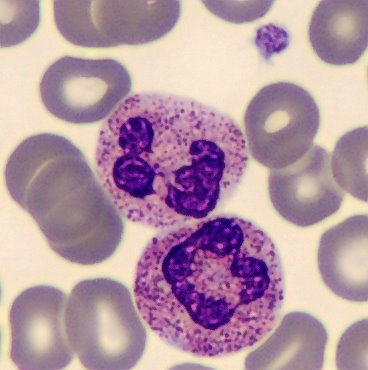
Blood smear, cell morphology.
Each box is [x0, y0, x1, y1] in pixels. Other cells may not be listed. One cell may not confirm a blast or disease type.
Neutrophil: [92, 87, 249, 231]
Neutrophil: [132, 210, 286, 360]